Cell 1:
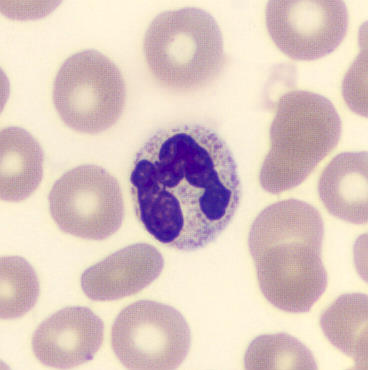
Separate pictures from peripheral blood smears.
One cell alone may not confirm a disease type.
Neutrophil.
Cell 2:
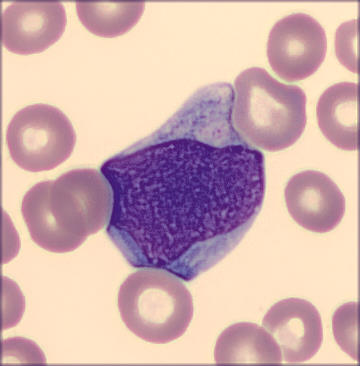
Hyperbasophilic/activated lymphocyte.